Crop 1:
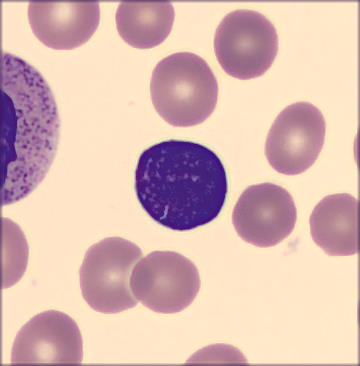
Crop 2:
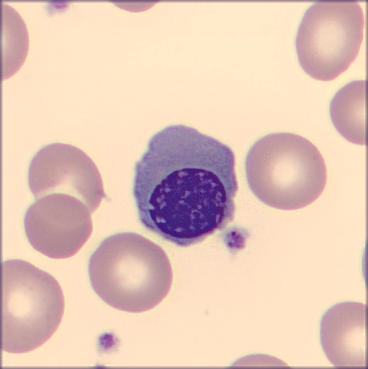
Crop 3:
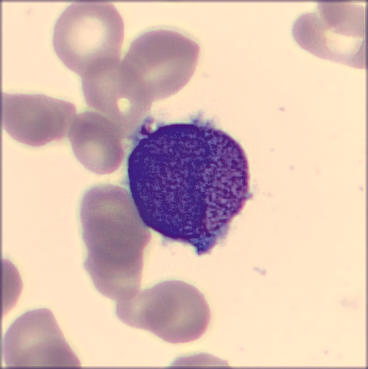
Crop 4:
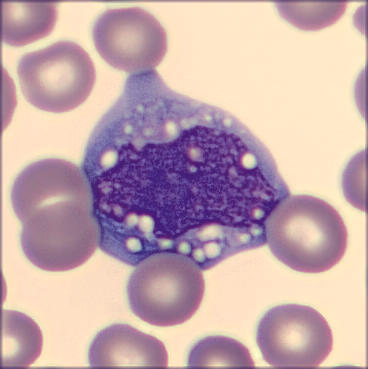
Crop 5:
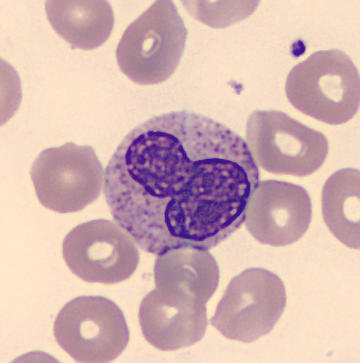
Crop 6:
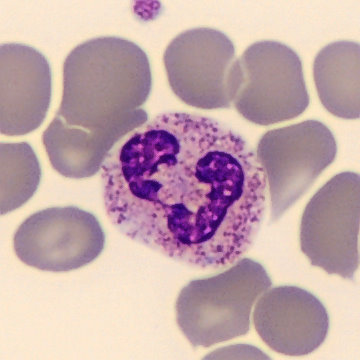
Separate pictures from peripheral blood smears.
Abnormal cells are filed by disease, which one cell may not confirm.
Crop 1: follicular lymphoma cell
Crop 2: erythroblast
Crop 3: acute promyelocytic leukemia (AML-M3) cell
Crop 4: lymphoblast
Crop 5: metamyelocyte
Crop 6: neutrophil